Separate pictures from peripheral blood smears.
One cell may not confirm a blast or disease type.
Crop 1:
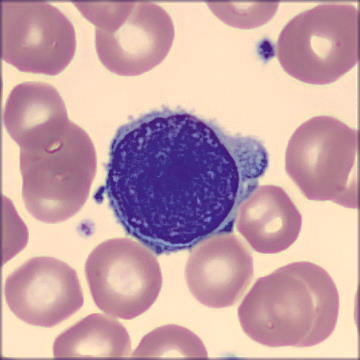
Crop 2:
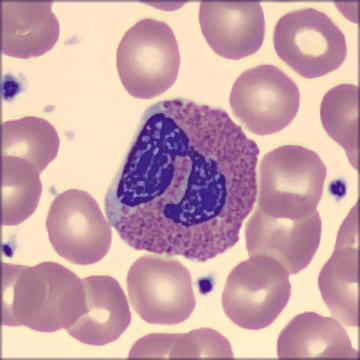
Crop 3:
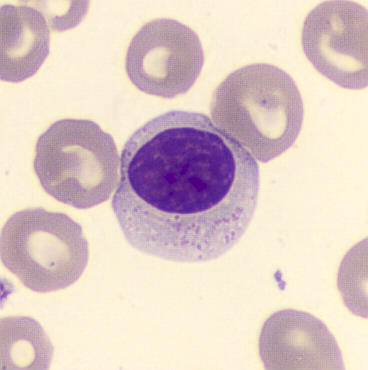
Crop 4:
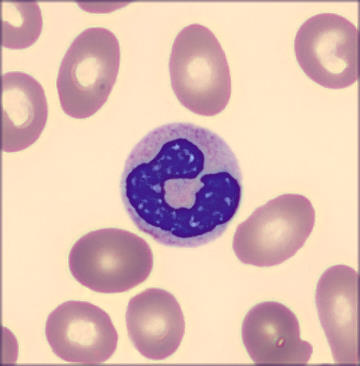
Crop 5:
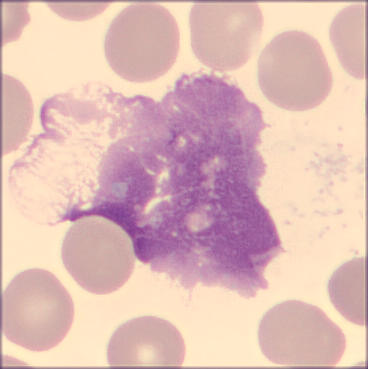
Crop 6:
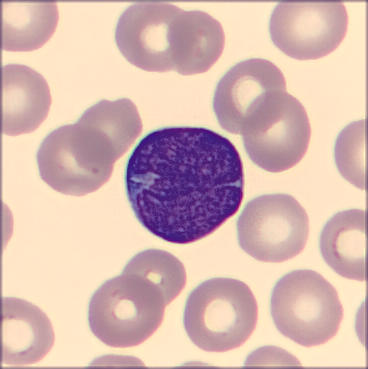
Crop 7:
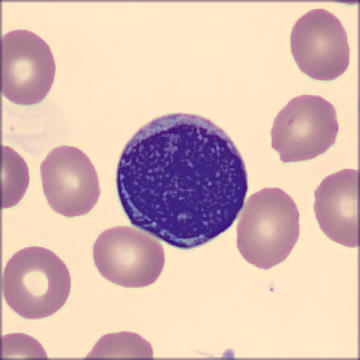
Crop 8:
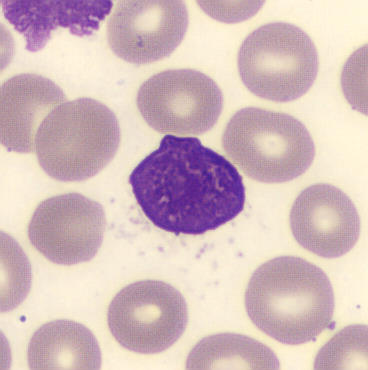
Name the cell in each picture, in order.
Crop 1: Sézary cell
Crop 2: eosinophil
Crop 3: large granular lymphocyte
Crop 4: neutrophil
Crop 5: lysed cell
Crop 6: lymphoblast
Crop 7: acute promyelocytic leukemia (AML-M3) cell
Crop 8: lysed cell